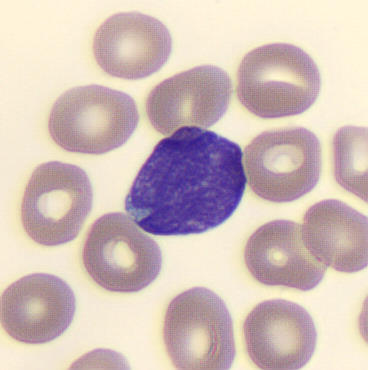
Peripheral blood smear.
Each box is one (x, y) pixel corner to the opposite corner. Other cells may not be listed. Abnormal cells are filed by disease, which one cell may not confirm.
Undifferentiated blast: (124, 122) to (249, 239)